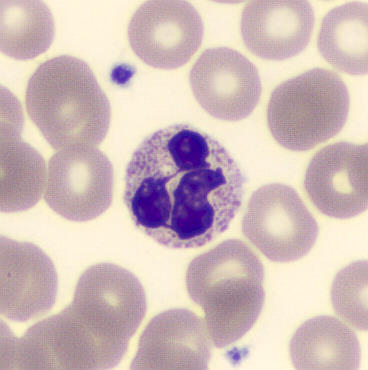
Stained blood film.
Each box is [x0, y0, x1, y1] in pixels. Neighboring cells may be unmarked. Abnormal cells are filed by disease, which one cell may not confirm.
[122, 122, 246, 252]: neutrophil